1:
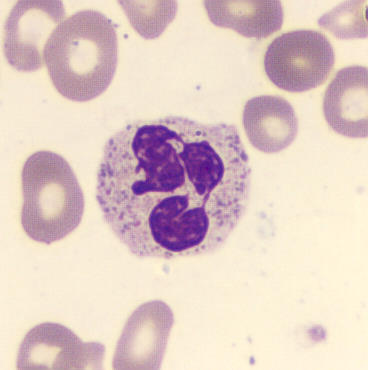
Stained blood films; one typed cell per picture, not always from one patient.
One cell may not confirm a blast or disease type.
Neutrophil.
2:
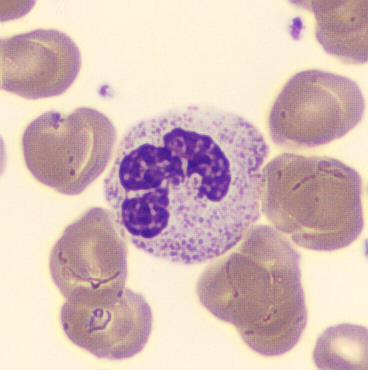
Neutrophil.